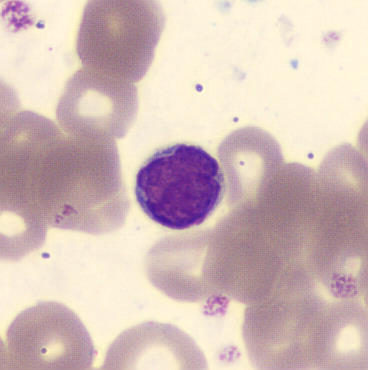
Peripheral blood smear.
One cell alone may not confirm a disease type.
This is a Sézary cell.